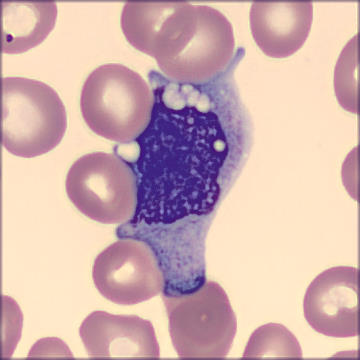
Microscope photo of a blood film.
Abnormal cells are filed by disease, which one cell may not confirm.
Classified as a monocyte.